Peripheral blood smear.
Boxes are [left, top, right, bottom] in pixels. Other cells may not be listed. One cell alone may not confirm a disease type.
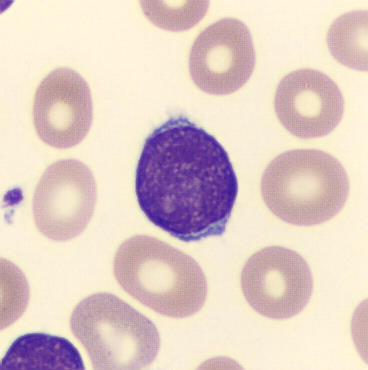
[133, 114, 240, 243]: mantle cell lymphoma cell